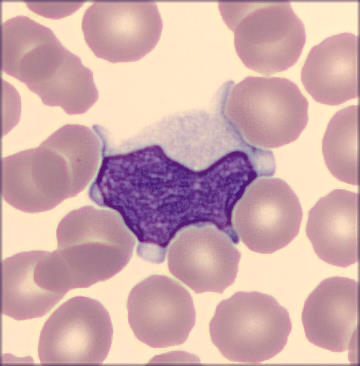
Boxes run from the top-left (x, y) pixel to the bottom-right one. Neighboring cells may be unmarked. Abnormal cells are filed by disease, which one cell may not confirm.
Peripheral blood smear.
(90, 108) to (261, 264): hyperbasophilic/activated lymphocyte